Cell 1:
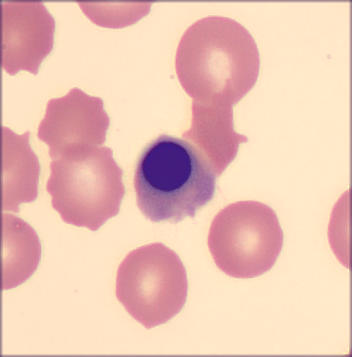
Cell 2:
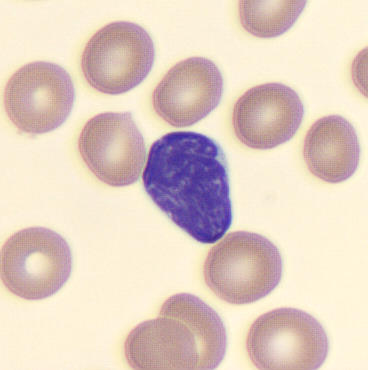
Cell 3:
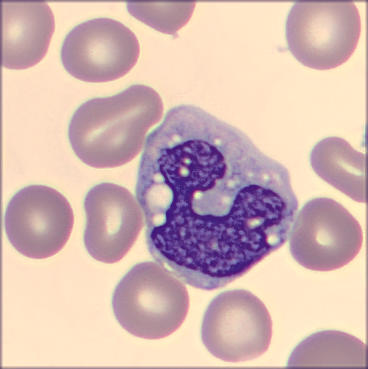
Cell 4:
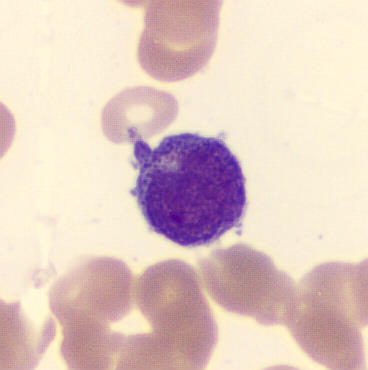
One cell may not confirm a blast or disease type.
Stained blood films; one typed cell per picture, not always from one patient.
Cell 1: erythroblast
Cell 2: lymphoblast
Cell 3: monocyte
Cell 4: acute promyelocytic leukemia (AML-M3) cell